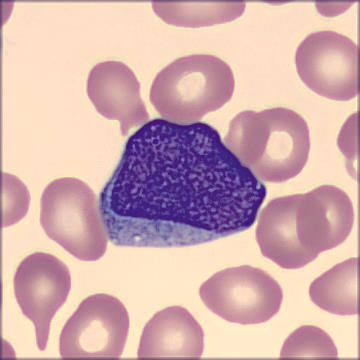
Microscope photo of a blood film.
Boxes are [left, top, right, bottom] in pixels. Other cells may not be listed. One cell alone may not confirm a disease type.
[95, 117, 265, 250]: undifferentiated blast